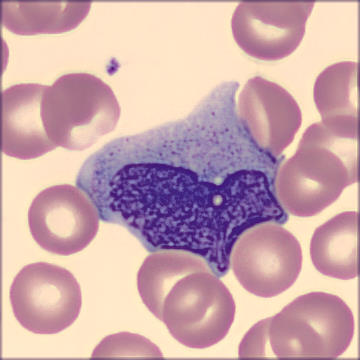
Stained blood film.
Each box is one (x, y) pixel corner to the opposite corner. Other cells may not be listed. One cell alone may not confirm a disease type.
Monocyte: (80, 84) to (287, 278)